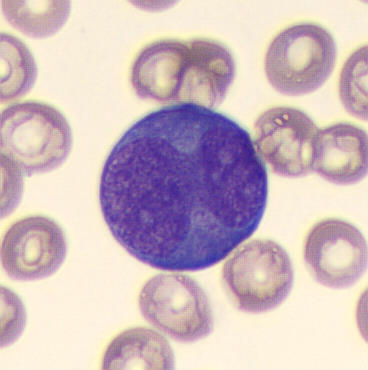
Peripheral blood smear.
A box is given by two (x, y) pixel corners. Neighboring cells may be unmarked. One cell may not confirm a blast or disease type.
(94, 100)-(272, 275): acute promyelocytic leukemia (AML-M3) cell